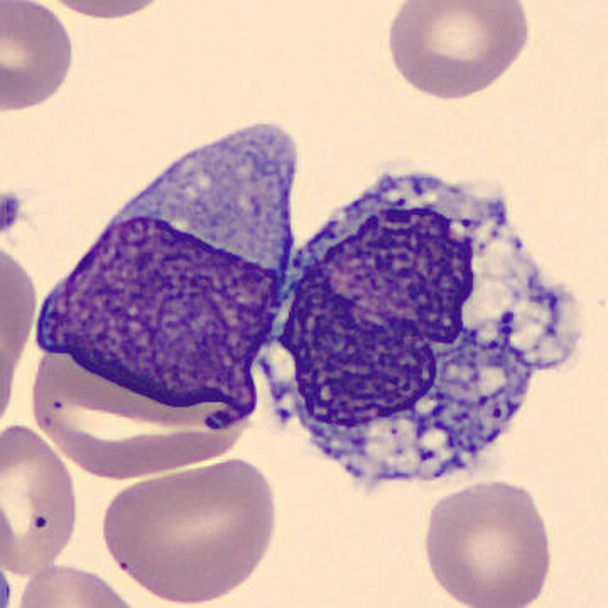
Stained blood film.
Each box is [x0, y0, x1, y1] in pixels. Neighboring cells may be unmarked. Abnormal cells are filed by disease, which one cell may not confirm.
[34, 121, 297, 481]: myeloblast
[307, 156, 539, 456]: monocyte